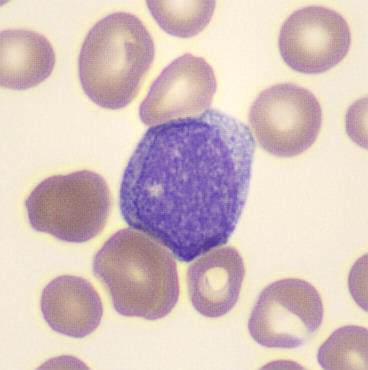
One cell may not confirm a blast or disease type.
Stained blood film.
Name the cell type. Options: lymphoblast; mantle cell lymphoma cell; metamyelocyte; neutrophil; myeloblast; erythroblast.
Myeloblast.